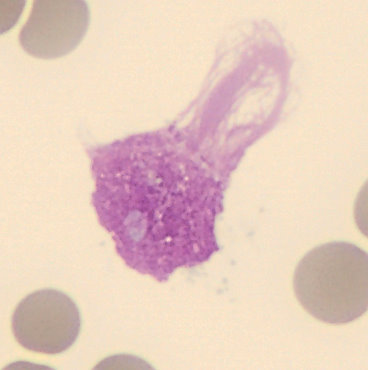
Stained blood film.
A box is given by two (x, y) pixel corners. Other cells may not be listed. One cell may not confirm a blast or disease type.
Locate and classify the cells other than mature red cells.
Lysed cell: (88, 127)-(227, 284)